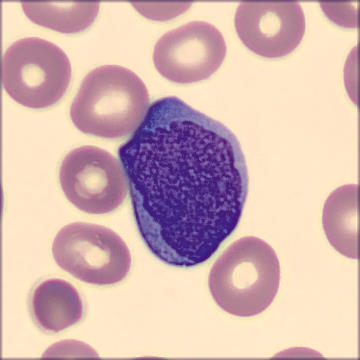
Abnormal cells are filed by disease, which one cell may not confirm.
Microscope photo of a blood film.
Classified as an acute promyelocytic leukemia (AML-M3) cell.